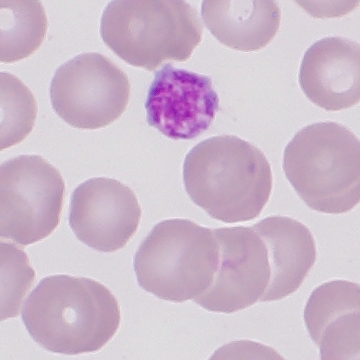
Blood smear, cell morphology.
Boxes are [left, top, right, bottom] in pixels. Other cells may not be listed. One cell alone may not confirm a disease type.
[143, 63, 220, 140]: giant platelet